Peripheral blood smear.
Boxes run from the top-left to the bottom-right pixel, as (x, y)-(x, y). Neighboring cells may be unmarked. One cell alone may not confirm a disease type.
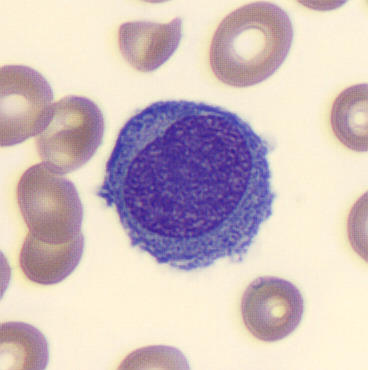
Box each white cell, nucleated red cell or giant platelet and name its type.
Monoblast: (97, 96)-(278, 275)